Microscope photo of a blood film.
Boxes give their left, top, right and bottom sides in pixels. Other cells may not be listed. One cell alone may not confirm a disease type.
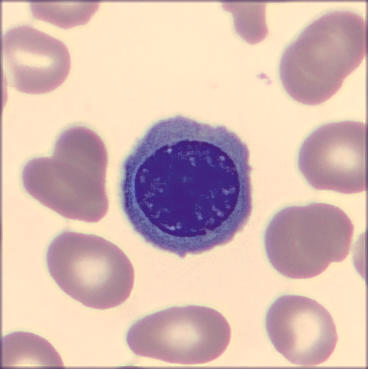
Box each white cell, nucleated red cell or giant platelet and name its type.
Erythroblast: left=117, top=115, right=255, bottom=259